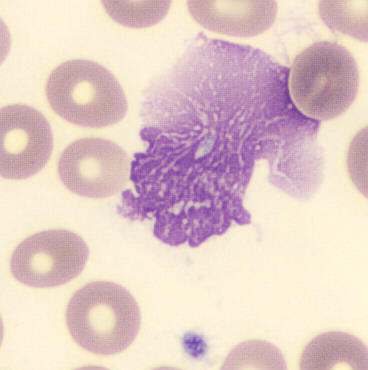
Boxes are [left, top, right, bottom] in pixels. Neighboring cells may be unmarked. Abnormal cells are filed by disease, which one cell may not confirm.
Peripheral blood smear.
Lysed cell: [121, 35, 318, 250]